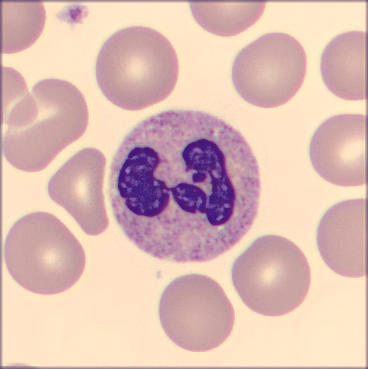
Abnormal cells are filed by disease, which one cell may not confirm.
Stained blood film.
Neutrophil.